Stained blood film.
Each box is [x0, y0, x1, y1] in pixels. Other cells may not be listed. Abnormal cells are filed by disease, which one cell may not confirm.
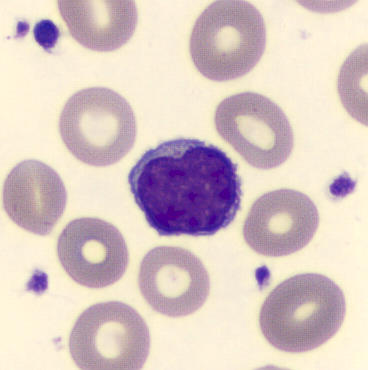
[128, 135, 243, 239]: lymphocyte